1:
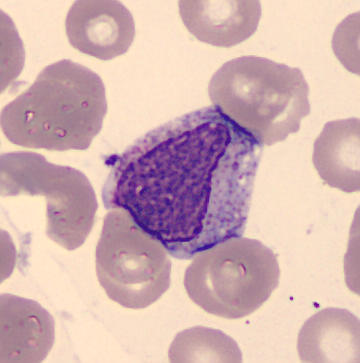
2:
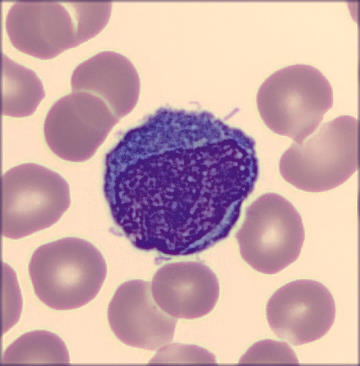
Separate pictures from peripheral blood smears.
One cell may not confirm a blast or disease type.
1: myelocyte
2: hyperbasophilic/activated lymphocyte